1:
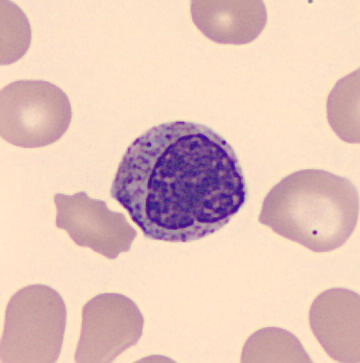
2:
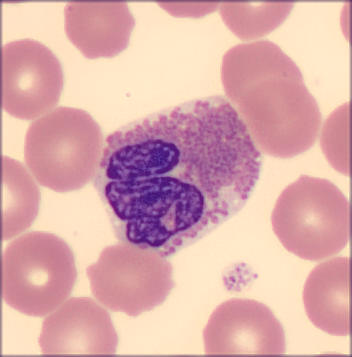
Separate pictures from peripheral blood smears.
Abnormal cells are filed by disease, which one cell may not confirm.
1: myelocyte
2: eosinophil